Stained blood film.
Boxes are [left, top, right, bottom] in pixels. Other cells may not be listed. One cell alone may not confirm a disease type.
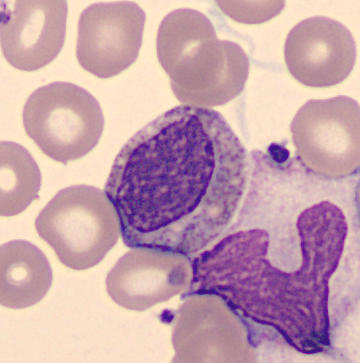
[104, 101, 247, 255]: myelocyte